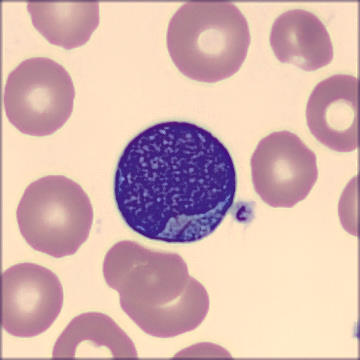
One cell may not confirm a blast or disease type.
Blood smear, cell morphology.
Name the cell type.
The cell is a myeloblast.